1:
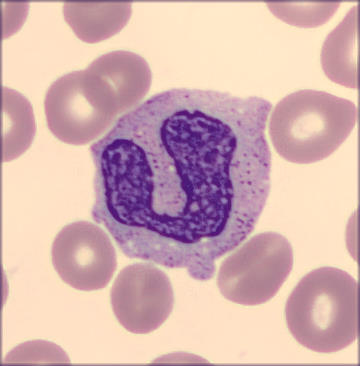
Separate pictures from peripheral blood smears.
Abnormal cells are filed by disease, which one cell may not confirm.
Monocyte.
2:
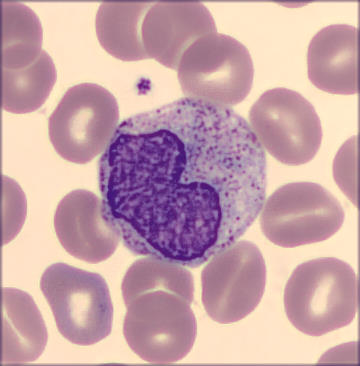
Metamyelocyte.
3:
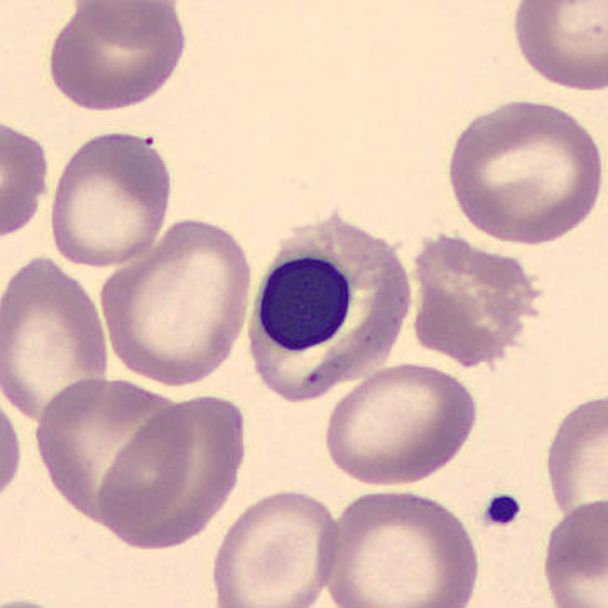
Erythroblast.
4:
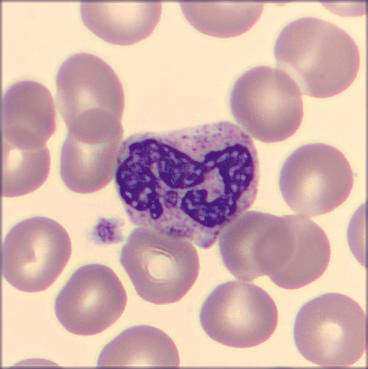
Neutrophil.
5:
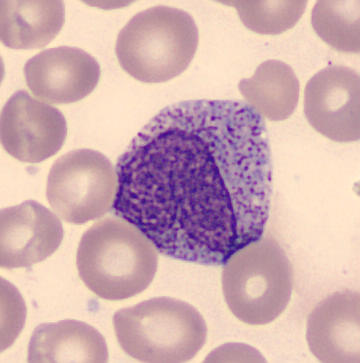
Myelocyte.
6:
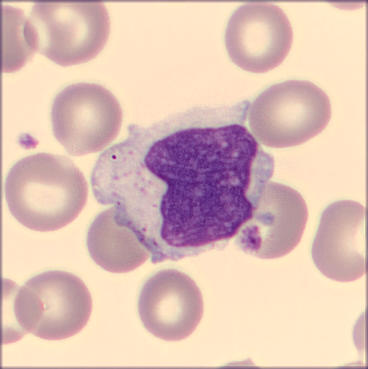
Large granular lymphocyte.